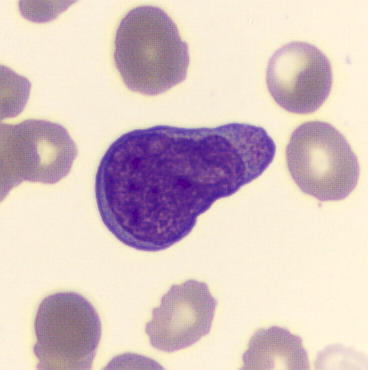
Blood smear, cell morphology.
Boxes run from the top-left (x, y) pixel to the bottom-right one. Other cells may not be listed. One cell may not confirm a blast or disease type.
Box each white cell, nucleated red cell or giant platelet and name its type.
Acute promyelocytic leukemia (AML-M3) cell: (92, 119) to (278, 255)